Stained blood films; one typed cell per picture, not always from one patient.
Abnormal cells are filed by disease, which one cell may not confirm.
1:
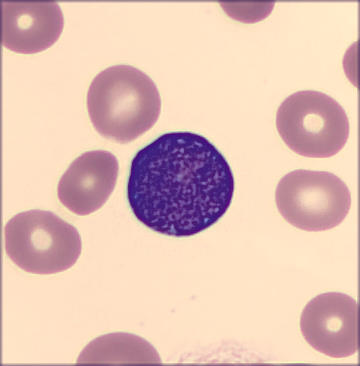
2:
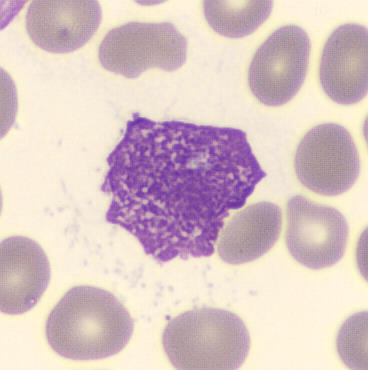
1: lymphoblast
2: lysed cell